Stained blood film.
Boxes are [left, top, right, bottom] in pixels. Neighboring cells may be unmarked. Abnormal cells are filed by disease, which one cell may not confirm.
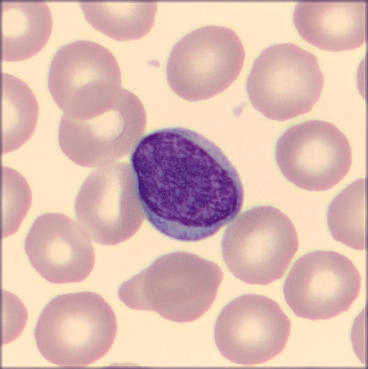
Lymphocyte: [130, 124, 243, 242]